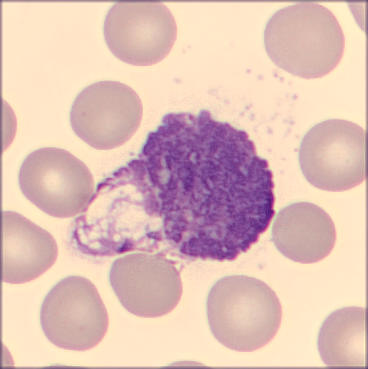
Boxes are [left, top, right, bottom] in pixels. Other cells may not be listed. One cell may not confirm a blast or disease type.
Blood smear, cell morphology.
[113, 109, 278, 263]: lysed cell